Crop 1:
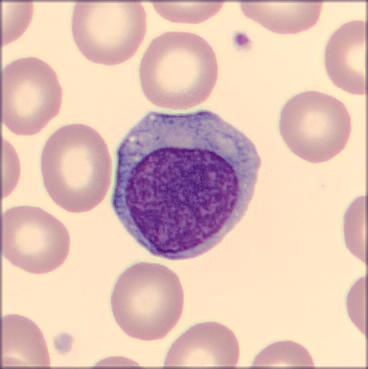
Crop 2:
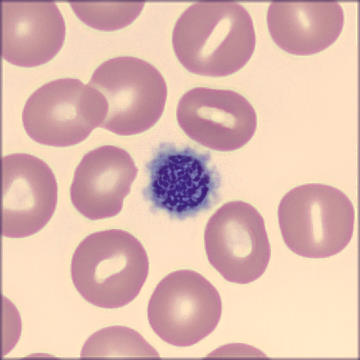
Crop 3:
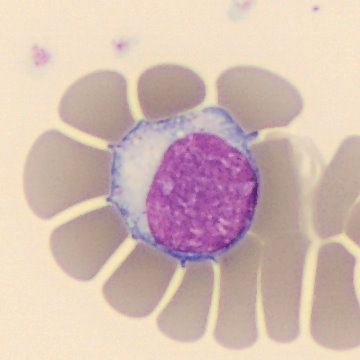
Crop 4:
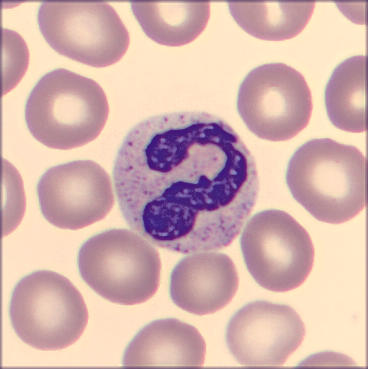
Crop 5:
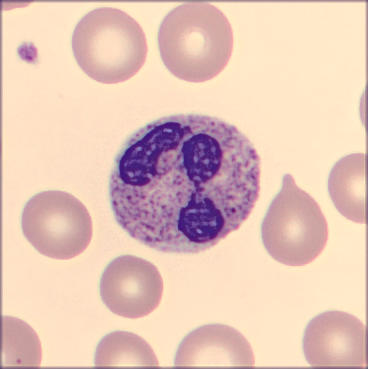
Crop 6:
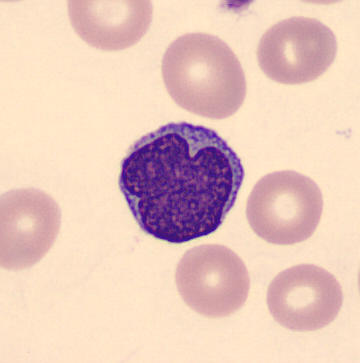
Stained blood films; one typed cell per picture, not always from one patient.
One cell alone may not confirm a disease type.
Crop 1: hyperbasophilic/activated lymphocyte
Crop 2: giant platelet
Crop 3: hyperbasophilic/activated lymphocyte
Crop 4: neutrophil
Crop 5: neutrophil
Crop 6: marginal zone lymphoma cell